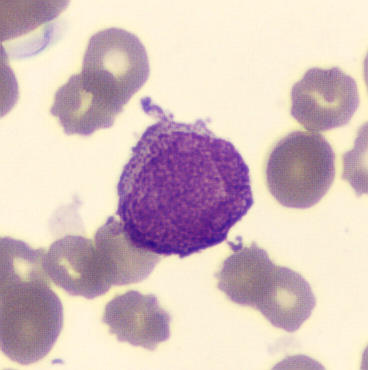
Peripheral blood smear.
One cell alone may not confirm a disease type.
Cell type: acute promyelocytic leukemia (AML-M3) cell.